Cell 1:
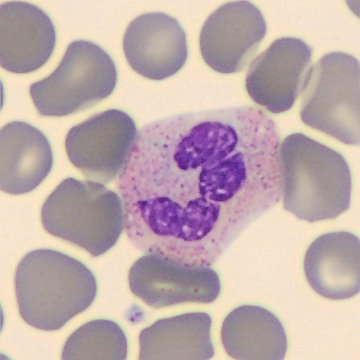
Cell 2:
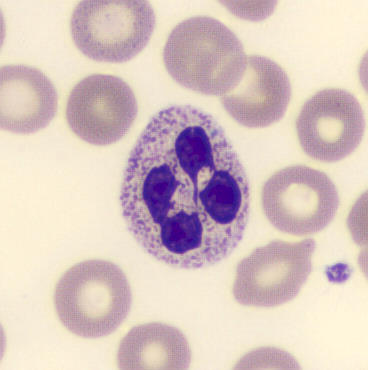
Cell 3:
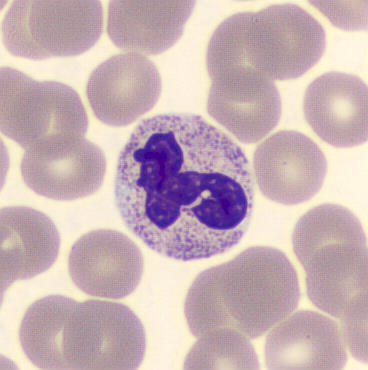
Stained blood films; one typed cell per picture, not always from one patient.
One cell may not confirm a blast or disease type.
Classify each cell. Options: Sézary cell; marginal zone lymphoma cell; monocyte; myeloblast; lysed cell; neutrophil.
Cell 1: neutrophil
Cell 2: neutrophil
Cell 3: neutrophil